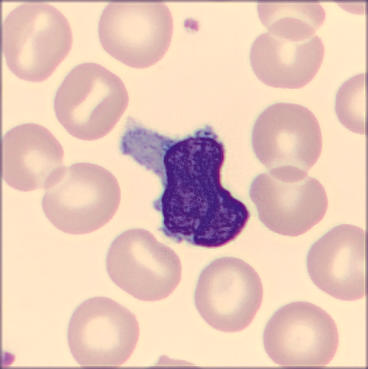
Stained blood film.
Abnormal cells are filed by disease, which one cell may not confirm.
Cell type: hyperbasophilic/activated lymphocyte.